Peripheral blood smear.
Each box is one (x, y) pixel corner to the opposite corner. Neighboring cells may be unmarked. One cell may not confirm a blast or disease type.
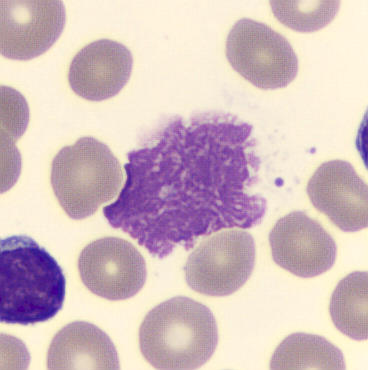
Lysed cell: (104, 105) to (266, 257)